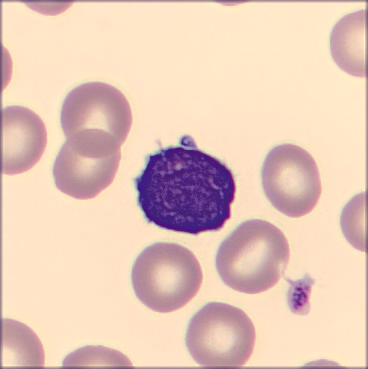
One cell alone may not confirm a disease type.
Stained blood film.
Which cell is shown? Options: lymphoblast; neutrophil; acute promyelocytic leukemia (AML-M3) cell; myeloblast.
Lymphoblast.